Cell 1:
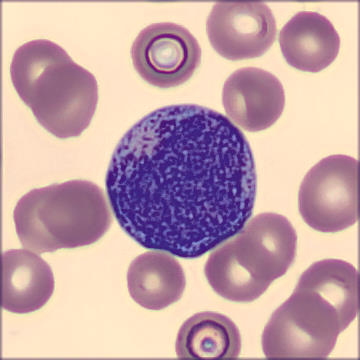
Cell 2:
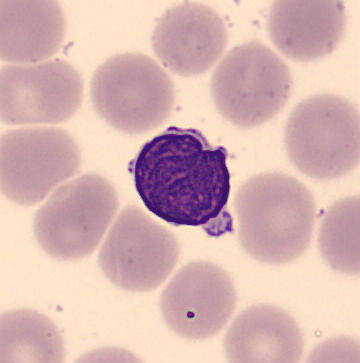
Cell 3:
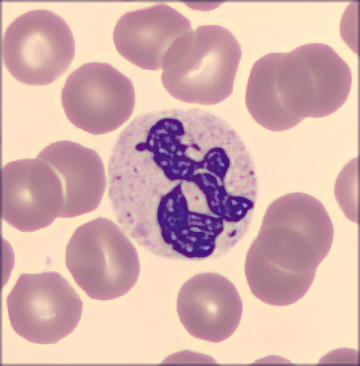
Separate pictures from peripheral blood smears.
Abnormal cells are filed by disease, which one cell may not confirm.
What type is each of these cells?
Cell 1: acute promyelocytic leukemia (AML-M3) cell
Cell 2: Sézary cell
Cell 3: neutrophil